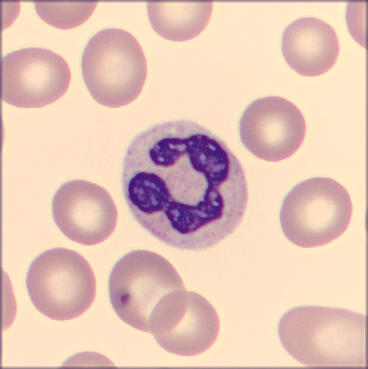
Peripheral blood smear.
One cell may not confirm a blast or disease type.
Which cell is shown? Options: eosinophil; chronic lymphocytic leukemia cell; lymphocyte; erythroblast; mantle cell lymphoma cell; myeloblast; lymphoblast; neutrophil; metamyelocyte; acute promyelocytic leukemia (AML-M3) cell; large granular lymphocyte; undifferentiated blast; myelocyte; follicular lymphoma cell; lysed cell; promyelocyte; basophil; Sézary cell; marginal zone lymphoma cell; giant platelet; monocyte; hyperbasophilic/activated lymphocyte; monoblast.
Neutrophil.